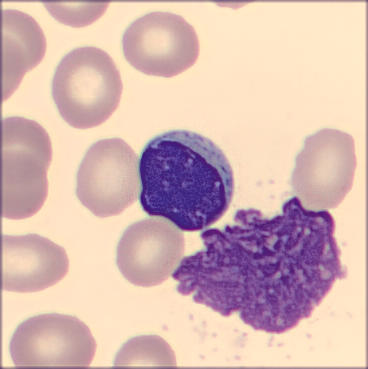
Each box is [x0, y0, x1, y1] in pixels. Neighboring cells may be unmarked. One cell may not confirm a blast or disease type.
Peripheral blood smear.
Chronic lymphocytic leukemia cell: [136, 126, 235, 231]
Lysed cell: [170, 193, 327, 326]